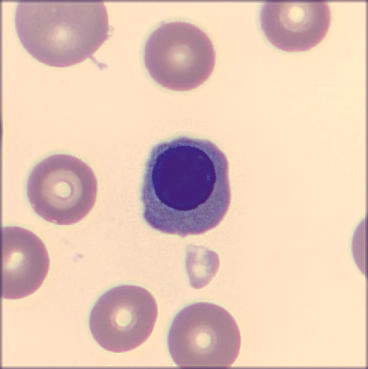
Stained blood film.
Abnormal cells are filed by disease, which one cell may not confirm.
Erythroblast.